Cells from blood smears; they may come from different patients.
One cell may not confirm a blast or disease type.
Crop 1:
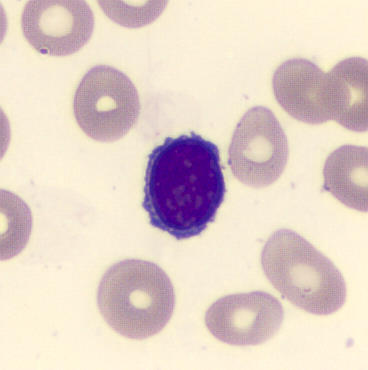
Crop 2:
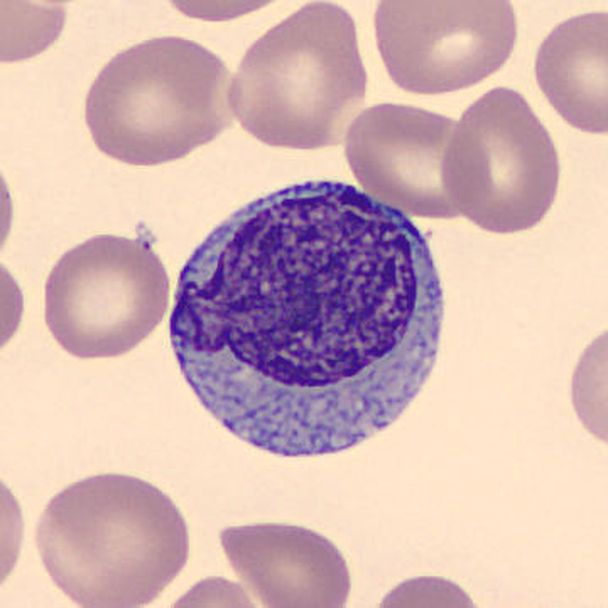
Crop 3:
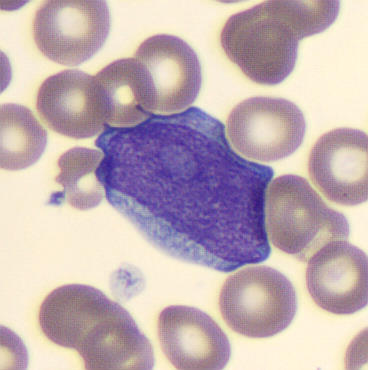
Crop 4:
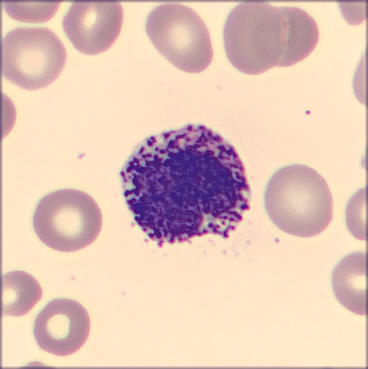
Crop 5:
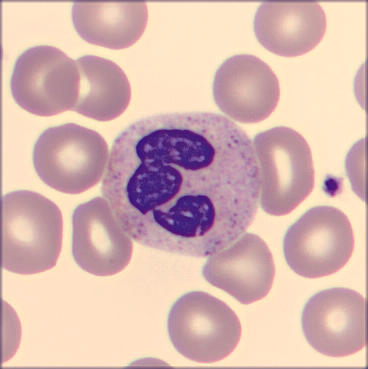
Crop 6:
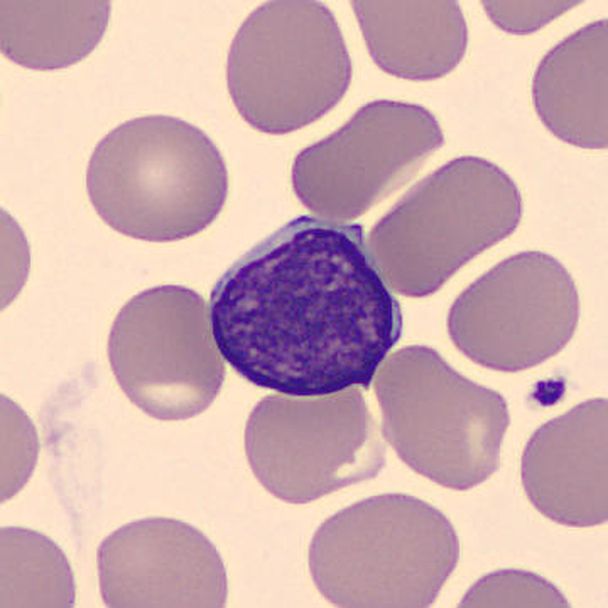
Crop 1: lymphocyte
Crop 2: monoblast
Crop 3: myeloblast
Crop 4: basophil
Crop 5: neutrophil
Crop 6: chronic lymphocytic leukemia cell